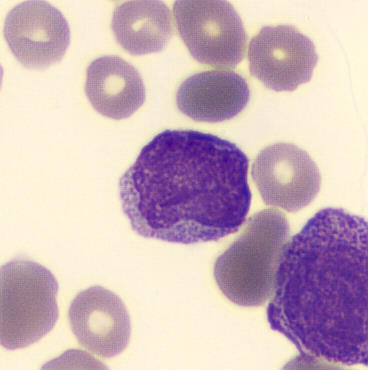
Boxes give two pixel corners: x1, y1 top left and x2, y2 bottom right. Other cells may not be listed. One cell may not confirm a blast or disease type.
Microscope photo of a blood film.
Acute promyelocytic leukemia (AML-M3) cell: x1=117 y1=126 x2=254 y2=247
Acute promyelocytic leukemia (AML-M3) cell: x1=258 y1=193 x2=368 y2=370